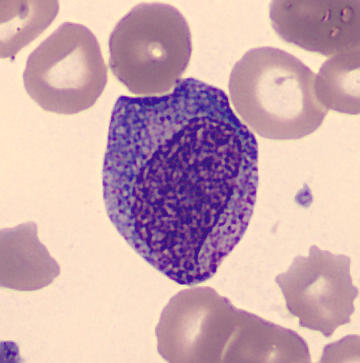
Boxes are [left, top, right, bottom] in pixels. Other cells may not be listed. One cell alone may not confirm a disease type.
Peripheral blood smear.
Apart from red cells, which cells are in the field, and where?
Promyelocyte: [98, 74, 258, 285]